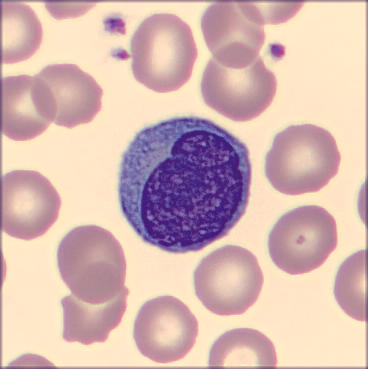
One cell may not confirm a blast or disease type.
Peripheral blood smear.
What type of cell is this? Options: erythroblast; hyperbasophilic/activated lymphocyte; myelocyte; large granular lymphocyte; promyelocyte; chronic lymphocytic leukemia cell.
Hyperbasophilic/activated lymphocyte.